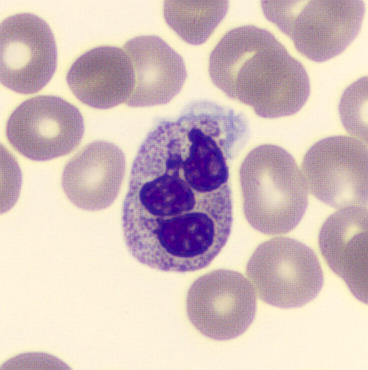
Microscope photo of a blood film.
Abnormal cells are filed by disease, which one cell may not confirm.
This is a neutrophil.